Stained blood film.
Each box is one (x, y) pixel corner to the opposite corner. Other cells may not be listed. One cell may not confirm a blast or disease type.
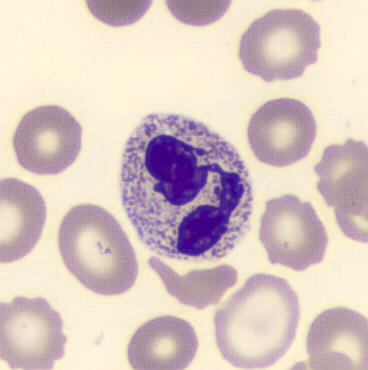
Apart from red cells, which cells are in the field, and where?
Neutrophil: (116, 110) to (256, 265)